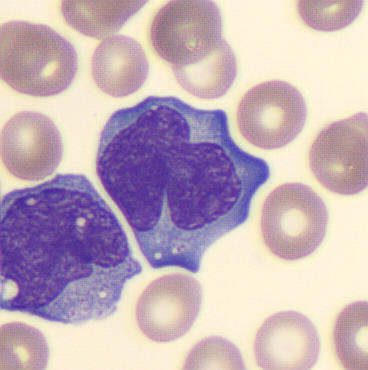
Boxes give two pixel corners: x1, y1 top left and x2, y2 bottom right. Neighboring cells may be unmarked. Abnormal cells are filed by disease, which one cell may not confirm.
Stained blood film.
Hyperbasophilic/activated lymphocyte: x1=0 y1=171 x2=141 y2=328
Hyperbasophilic/activated lymphocyte: x1=92 y1=87 x2=271 y2=276